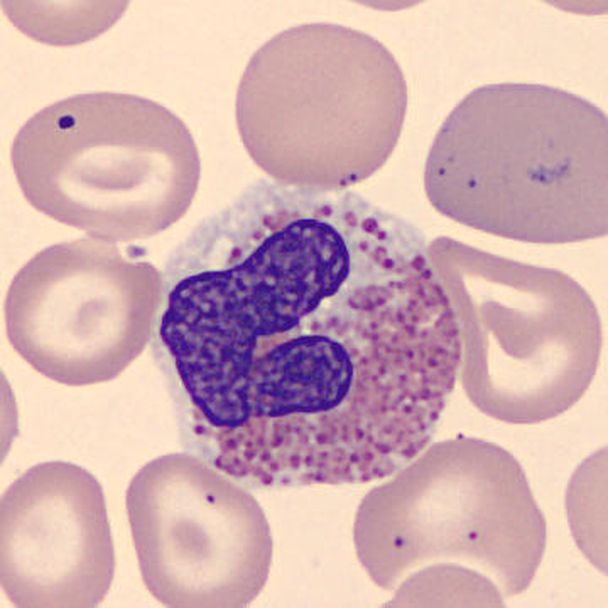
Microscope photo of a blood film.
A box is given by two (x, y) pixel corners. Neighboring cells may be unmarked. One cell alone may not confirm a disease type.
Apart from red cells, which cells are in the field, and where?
Eosinophil: (155, 174)-(457, 488)